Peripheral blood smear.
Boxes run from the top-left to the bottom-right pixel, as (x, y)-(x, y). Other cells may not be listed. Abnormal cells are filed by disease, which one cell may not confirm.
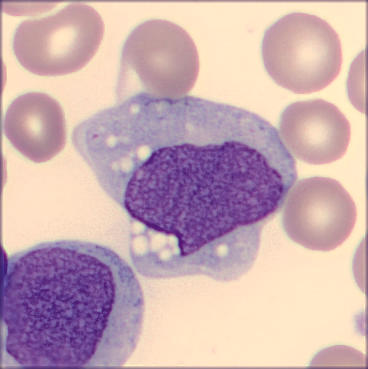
(18, 217)-(137, 362): monocyte
(75, 86)-(296, 285): monocyte